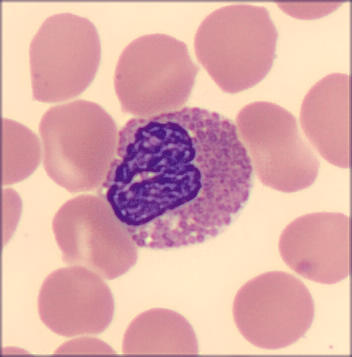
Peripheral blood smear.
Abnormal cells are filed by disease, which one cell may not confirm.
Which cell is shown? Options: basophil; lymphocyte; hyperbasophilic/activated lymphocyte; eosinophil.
This is an eosinophil.